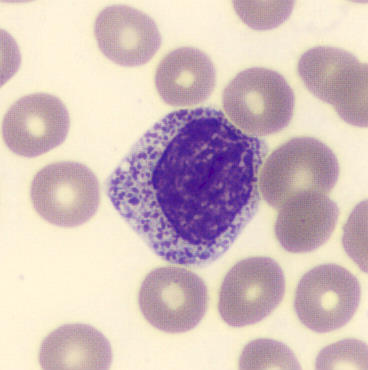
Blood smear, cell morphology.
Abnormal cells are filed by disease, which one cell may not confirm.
Myelocyte.